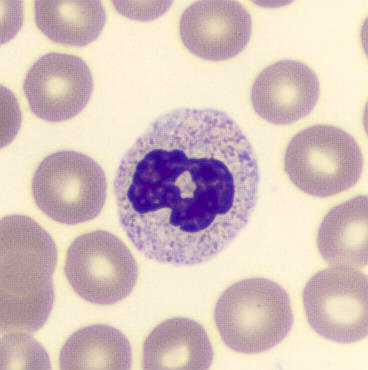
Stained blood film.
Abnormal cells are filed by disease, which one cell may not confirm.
Cell type: neutrophil.